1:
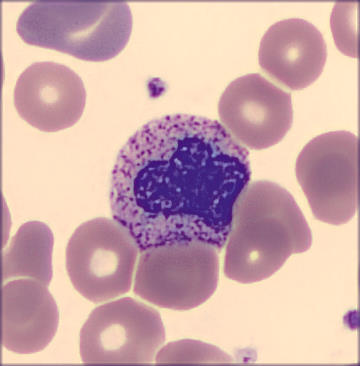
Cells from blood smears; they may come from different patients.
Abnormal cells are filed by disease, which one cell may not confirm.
Neutrophil.
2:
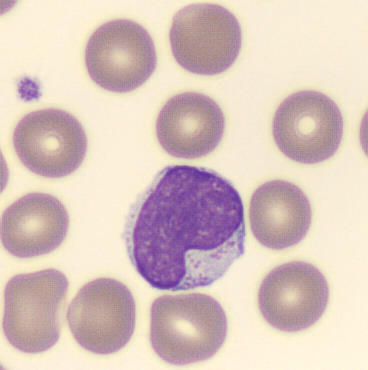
Large granular lymphocyte.
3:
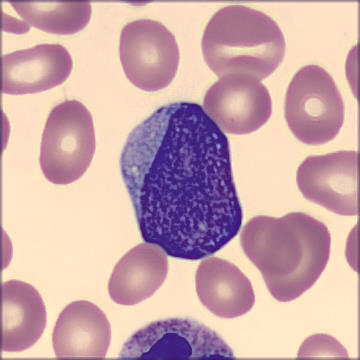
Undifferentiated blast.
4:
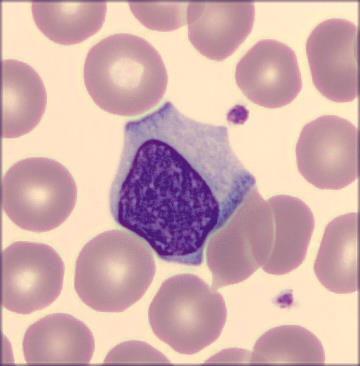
Hyperbasophilic/activated lymphocyte.